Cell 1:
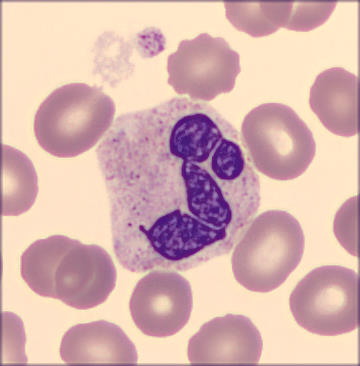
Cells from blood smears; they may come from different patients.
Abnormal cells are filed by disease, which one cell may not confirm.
Neutrophil.
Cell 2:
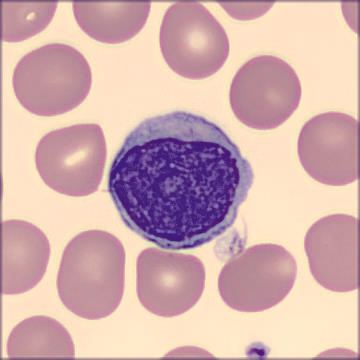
Chronic lymphocytic leukemia cell.